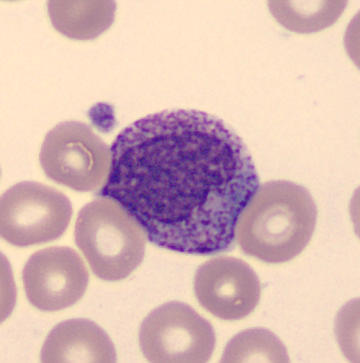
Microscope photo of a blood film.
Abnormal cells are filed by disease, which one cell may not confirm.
Classified as a myelocyte.